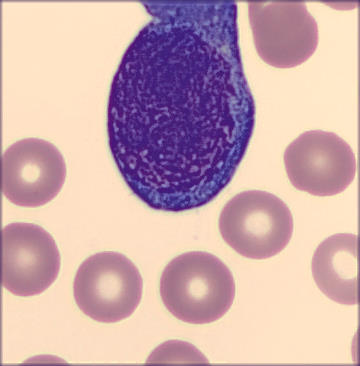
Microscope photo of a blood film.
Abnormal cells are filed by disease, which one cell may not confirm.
Classified as a hyperbasophilic/activated lymphocyte.